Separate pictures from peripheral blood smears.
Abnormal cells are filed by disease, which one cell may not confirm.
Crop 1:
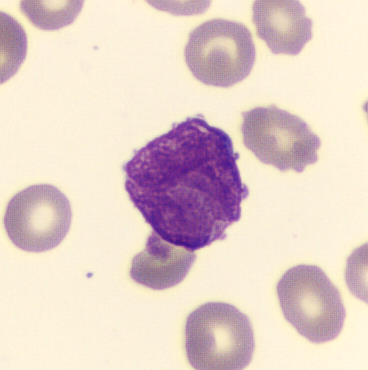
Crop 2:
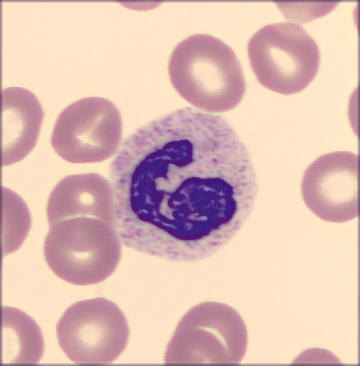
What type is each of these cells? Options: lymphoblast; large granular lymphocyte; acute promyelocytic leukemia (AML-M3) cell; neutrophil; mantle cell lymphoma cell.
Crop 1: acute promyelocytic leukemia (AML-M3) cell
Crop 2: neutrophil